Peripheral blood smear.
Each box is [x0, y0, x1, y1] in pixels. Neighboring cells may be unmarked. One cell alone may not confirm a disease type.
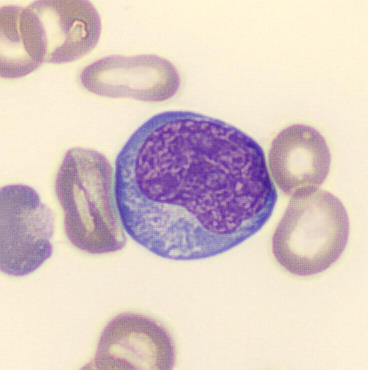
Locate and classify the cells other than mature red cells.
Hyperbasophilic/activated lymphocyte: [110, 105, 280, 264]